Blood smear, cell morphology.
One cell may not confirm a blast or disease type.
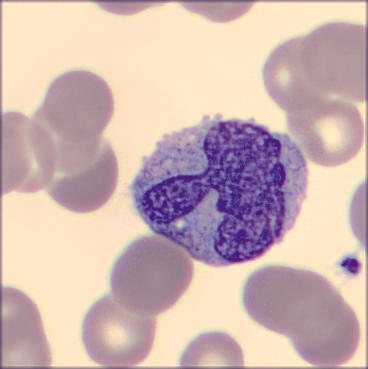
Monocyte.